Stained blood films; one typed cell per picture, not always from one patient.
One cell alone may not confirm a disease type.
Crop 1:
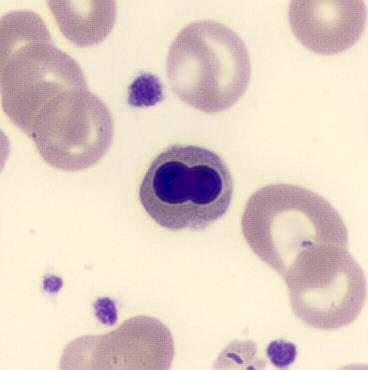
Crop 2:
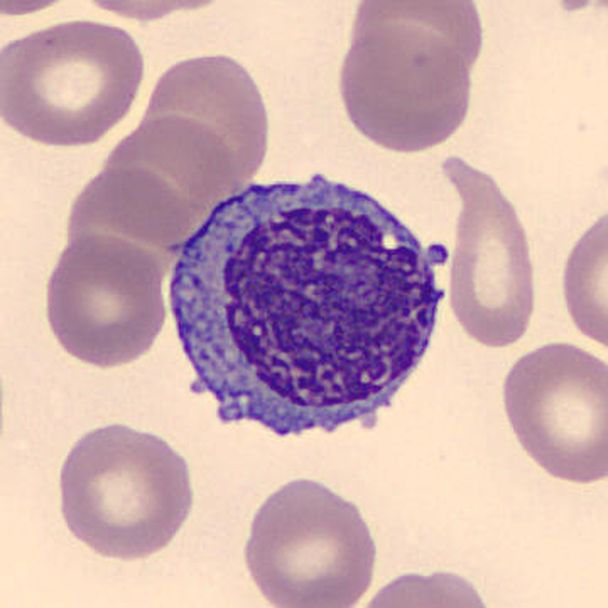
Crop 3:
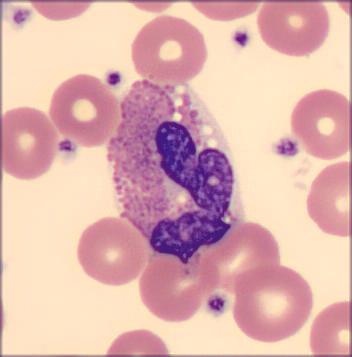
Crop 1: erythroblast
Crop 2: monoblast
Crop 3: eosinophil